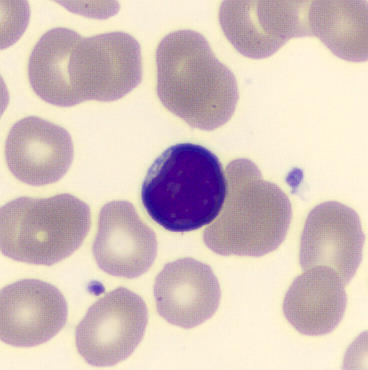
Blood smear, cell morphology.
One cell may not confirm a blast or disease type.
The cell is a chronic lymphocytic leukemia cell.